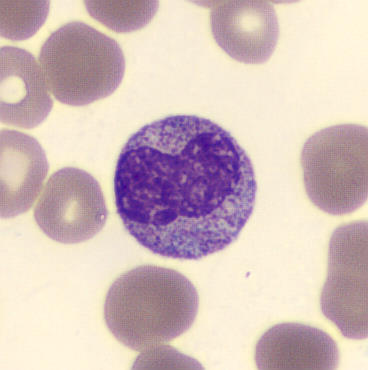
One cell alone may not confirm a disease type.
Blood smear, cell morphology.
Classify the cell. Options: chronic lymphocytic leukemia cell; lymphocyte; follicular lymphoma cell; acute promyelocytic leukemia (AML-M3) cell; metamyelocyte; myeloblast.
Metamyelocyte.